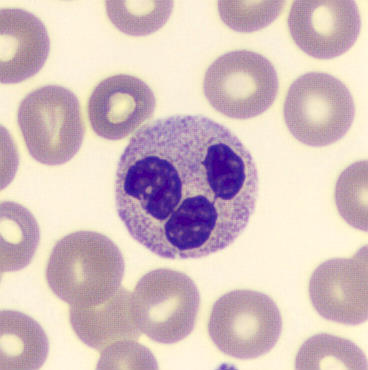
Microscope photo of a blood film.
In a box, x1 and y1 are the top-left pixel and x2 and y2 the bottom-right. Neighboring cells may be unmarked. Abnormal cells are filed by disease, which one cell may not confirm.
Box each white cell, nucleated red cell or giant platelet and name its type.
Neutrophil: x1=112 y1=112 x2=263 y2=263